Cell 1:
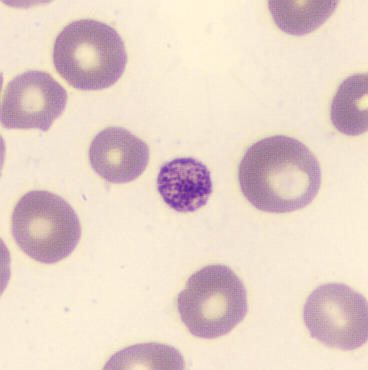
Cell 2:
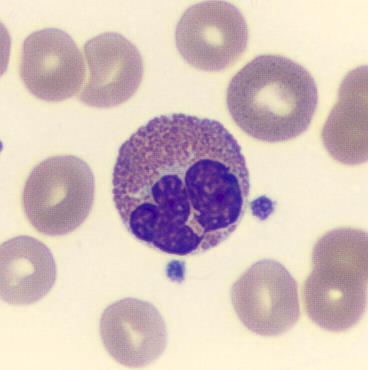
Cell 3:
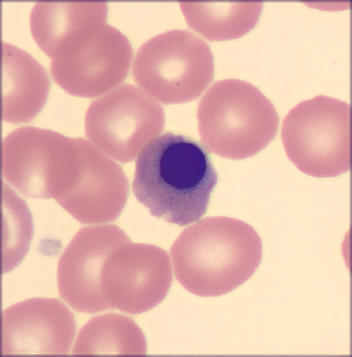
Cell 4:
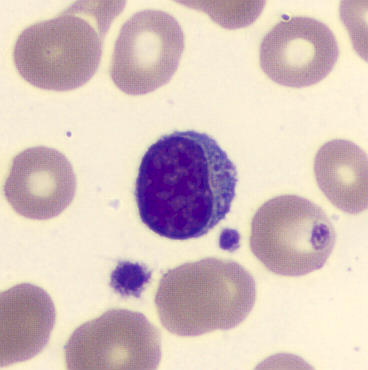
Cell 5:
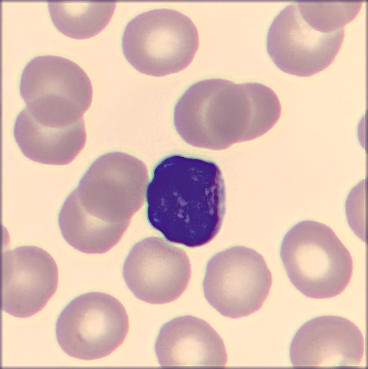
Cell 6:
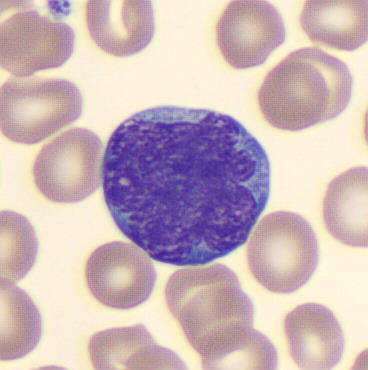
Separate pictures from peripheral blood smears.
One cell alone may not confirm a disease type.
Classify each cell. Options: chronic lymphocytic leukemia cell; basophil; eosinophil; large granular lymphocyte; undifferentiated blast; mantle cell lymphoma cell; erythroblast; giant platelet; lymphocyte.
Cell 1: giant platelet
Cell 2: eosinophil
Cell 3: erythroblast
Cell 4: large granular lymphocyte
Cell 5: chronic lymphocytic leukemia cell
Cell 6: mantle cell lymphoma cell